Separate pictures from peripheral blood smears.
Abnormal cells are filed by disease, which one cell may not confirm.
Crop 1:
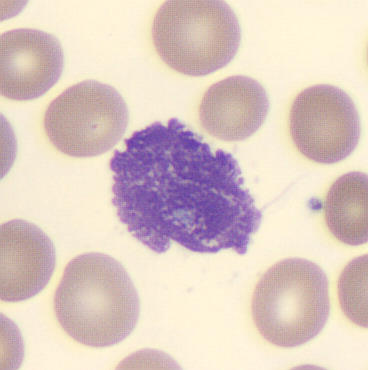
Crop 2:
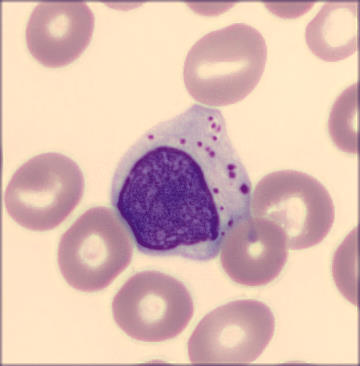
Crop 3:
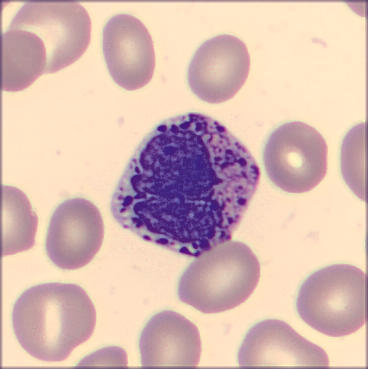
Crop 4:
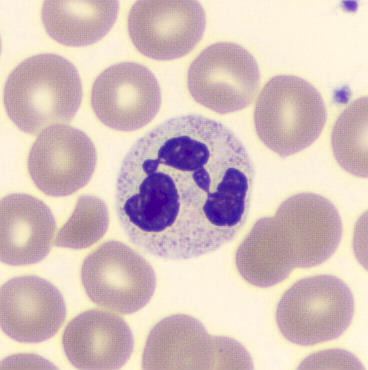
Crop 1: lysed cell
Crop 2: large granular lymphocyte
Crop 3: basophil
Crop 4: neutrophil